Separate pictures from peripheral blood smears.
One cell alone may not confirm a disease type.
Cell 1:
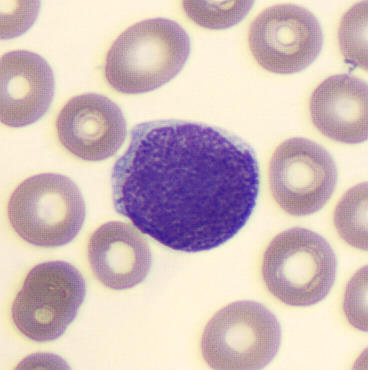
Undifferentiated blast.
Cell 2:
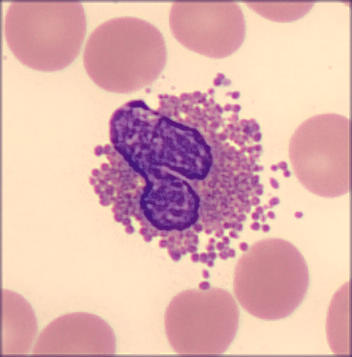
Eosinophil.